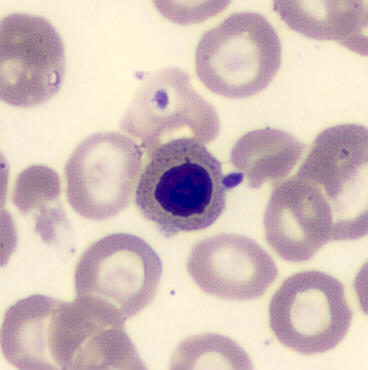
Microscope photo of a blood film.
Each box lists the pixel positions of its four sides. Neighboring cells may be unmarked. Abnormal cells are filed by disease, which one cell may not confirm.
Erythroblast: left=135, top=136, right=225, bottom=237